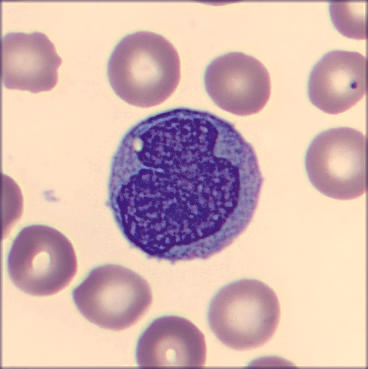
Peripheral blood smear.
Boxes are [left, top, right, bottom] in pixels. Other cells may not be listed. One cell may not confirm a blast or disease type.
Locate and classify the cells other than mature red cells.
Monocyte: [104, 106, 263, 264]